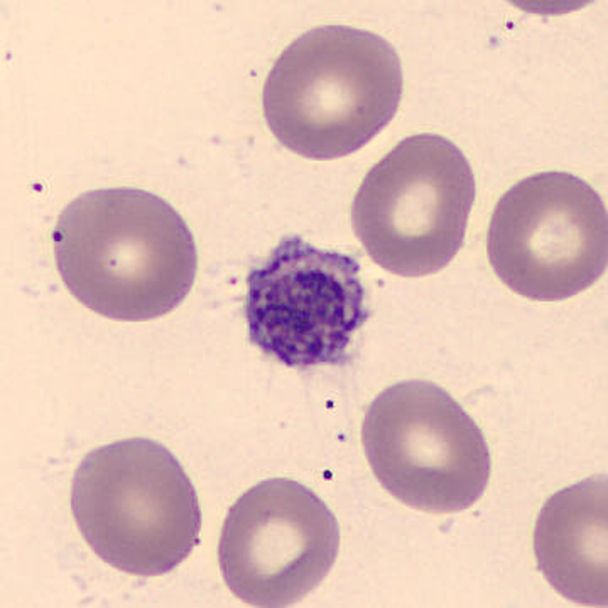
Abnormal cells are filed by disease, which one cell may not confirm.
Microscope photo of a blood film.
Cell type: giant platelet.